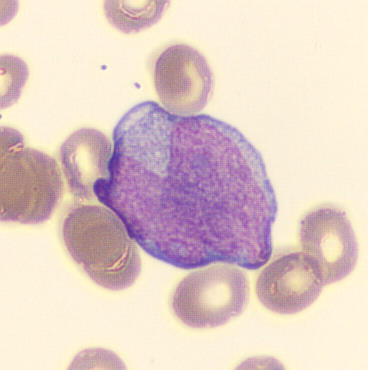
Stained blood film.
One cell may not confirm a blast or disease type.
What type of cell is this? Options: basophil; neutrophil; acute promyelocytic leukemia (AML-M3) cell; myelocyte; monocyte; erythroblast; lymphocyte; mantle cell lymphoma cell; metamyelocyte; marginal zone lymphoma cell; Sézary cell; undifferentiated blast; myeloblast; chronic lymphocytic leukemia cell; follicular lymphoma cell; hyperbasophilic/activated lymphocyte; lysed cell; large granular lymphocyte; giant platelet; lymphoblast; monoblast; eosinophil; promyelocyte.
Acute promyelocytic leukemia (AML-M3) cell.